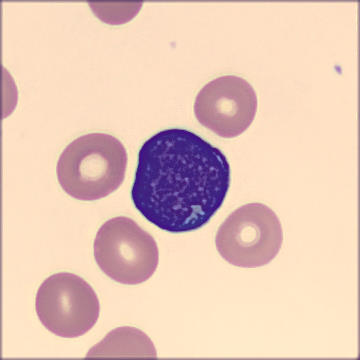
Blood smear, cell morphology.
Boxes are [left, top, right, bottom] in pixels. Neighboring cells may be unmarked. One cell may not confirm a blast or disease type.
[130, 125, 232, 234]: lymphoblast